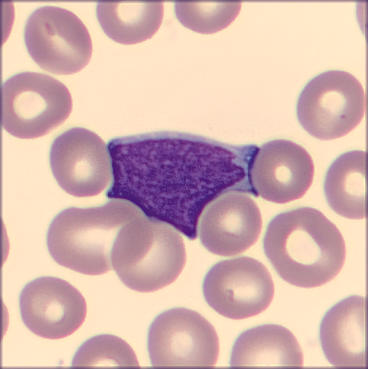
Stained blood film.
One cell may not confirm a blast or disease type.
This is an undifferentiated blast.